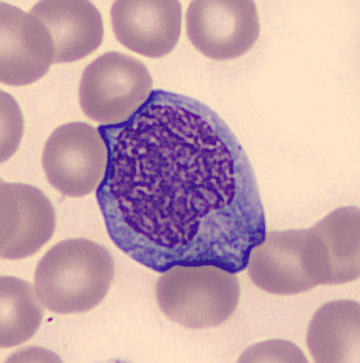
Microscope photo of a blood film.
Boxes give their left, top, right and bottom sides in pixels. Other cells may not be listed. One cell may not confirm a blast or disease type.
Hyperbasophilic/activated lymphocyte: left=92, top=88, right=262, bottom=276